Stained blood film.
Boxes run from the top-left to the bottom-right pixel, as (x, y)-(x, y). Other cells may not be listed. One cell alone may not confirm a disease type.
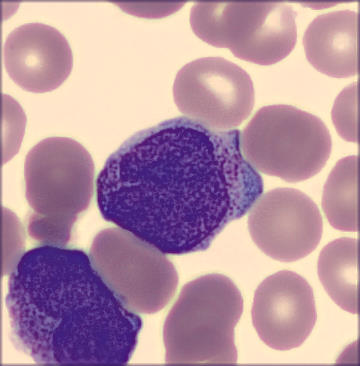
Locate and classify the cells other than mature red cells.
Acute promyelocytic leukemia (AML-M3) cell: (4, 242)-(143, 366)
Acute promyelocytic leukemia (AML-M3) cell: (94, 115)-(261, 256)